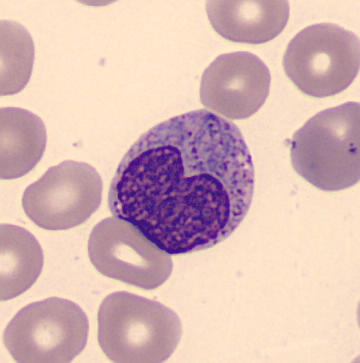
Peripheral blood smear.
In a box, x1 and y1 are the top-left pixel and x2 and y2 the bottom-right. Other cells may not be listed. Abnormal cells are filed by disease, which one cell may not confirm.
x1=106 y1=108 x2=256 y2=257: metamyelocyte